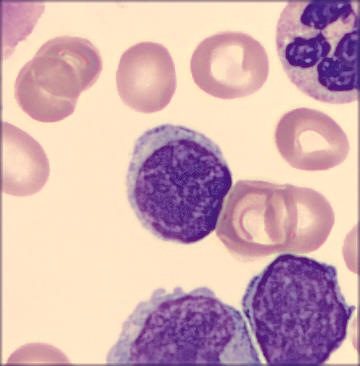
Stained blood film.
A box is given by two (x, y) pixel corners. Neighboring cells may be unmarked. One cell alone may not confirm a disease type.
(125, 121)-(232, 246): chronic lymphocytic leukemia cell
(240, 251)-(352, 364): chronic lymphocytic leukemia cell